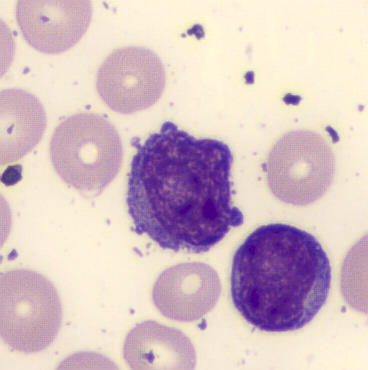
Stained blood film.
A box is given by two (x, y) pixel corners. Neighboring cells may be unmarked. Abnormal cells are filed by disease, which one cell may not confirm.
Lymphoblast: (124, 121)-(243, 256)
Lymphoblast: (227, 219)-(333, 333)